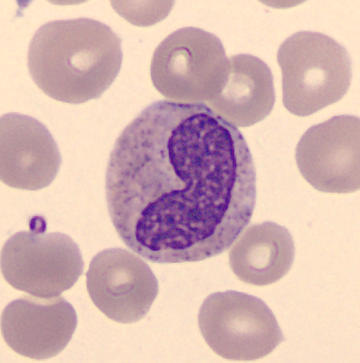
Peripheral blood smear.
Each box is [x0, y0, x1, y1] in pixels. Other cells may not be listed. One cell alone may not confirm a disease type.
Metamyelocyte: [102, 99, 258, 265]